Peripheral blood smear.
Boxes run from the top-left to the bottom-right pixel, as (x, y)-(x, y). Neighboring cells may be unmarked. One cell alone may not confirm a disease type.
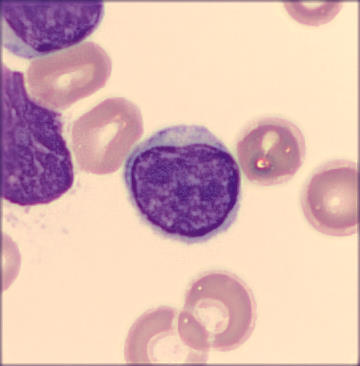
Lysed cell: (0, 71)-(81, 223)
Chronic lymphocytic leukemia cell: (123, 122)-(242, 245)